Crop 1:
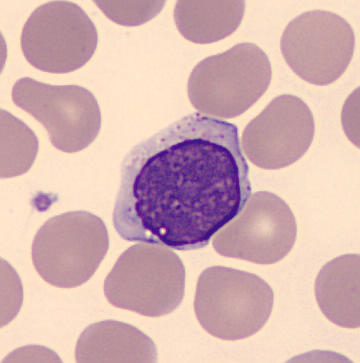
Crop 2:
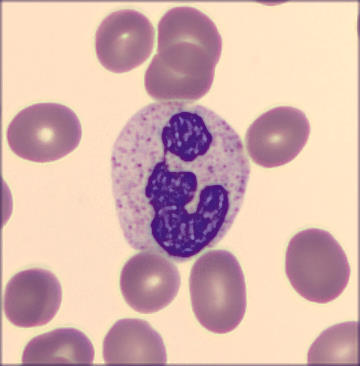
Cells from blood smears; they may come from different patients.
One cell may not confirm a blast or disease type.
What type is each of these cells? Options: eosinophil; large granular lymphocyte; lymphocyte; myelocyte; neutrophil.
Crop 1: large granular lymphocyte
Crop 2: neutrophil